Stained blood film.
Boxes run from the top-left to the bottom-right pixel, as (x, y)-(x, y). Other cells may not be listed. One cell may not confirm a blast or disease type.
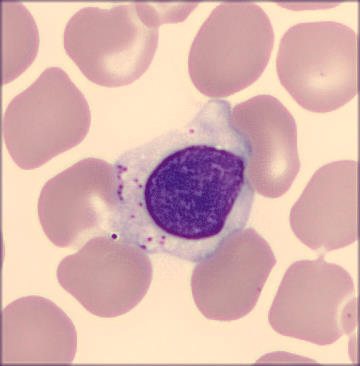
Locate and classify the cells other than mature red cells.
Large granular lymphocyte: (114, 102)-(254, 264)